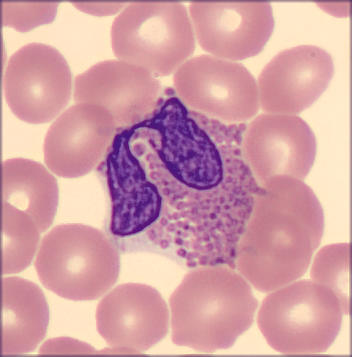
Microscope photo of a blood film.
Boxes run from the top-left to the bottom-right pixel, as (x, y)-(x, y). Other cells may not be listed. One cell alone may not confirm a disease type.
(100, 93)-(256, 270): eosinophil